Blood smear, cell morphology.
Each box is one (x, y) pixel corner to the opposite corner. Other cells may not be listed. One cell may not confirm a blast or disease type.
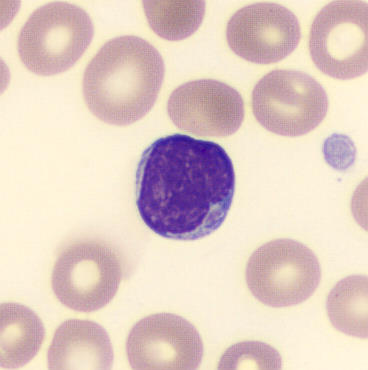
Lymphocyte: (132, 134) to (238, 244)